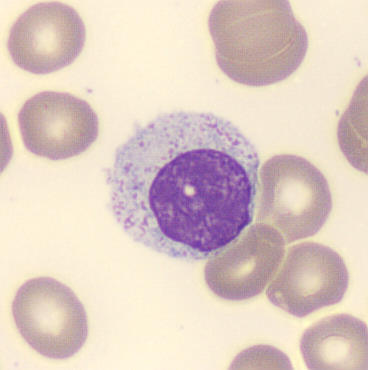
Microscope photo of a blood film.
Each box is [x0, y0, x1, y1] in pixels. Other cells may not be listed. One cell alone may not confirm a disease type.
Large granular lymphocyte: [104, 104, 261, 264]